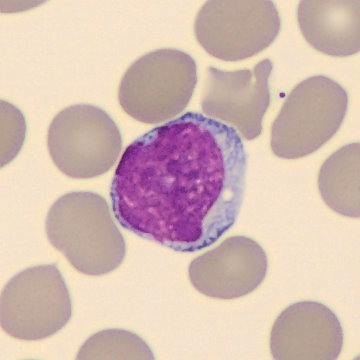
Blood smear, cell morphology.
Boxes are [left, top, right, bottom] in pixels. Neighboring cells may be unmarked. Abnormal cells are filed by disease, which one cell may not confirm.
Chronic lymphocytic leukemia cell: [107, 111, 250, 256]